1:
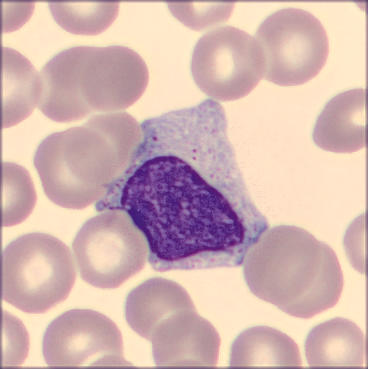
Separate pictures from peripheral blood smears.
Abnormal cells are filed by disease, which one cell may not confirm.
Large granular lymphocyte.
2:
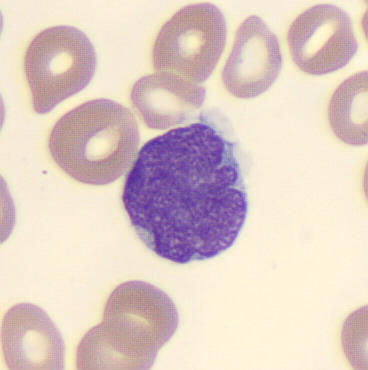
Mantle cell lymphoma cell.
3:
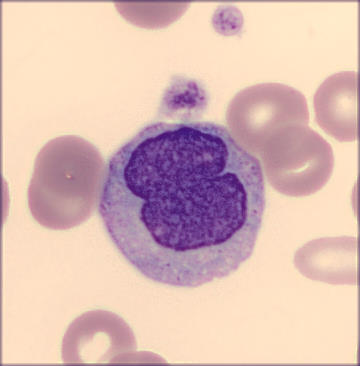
Monocyte.
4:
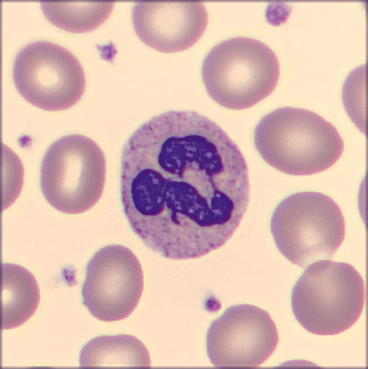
Neutrophil.